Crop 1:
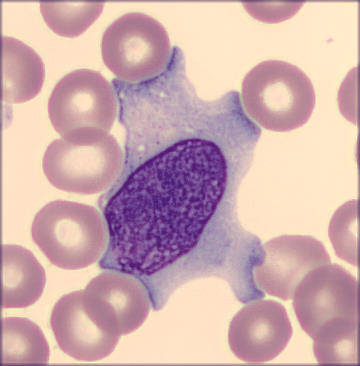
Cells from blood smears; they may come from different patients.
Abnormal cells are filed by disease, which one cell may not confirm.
Hyperbasophilic/activated lymphocyte.
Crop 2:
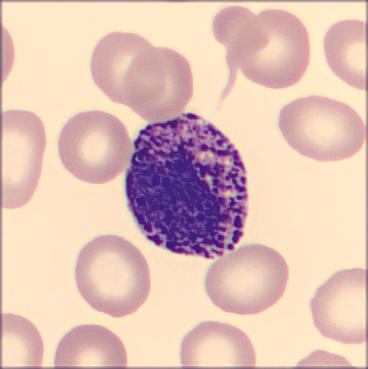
Basophil.